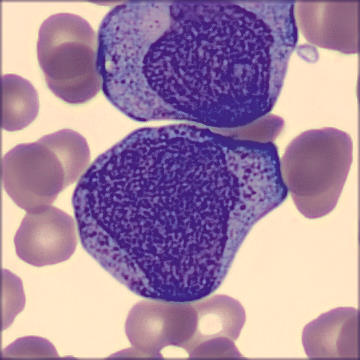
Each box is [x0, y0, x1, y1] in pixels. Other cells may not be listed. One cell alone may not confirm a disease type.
Peripheral blood smear.
Acute promyelocytic leukemia (AML-M3) cell: [68, 119, 290, 303]